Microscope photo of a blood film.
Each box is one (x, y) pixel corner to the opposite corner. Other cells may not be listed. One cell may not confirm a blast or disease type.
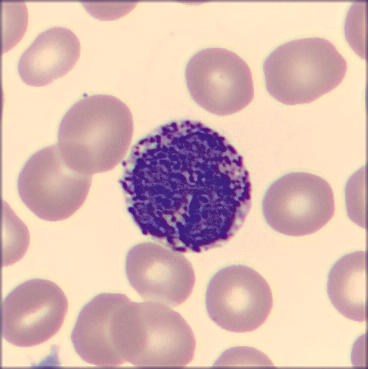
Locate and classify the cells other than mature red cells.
Basophil: (119, 117) to (254, 256)